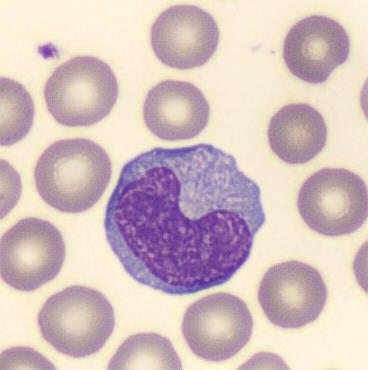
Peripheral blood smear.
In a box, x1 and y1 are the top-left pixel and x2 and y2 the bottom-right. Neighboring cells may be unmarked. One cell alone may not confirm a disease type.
x1=100 y1=138 x2=267 y2=296: hyperbasophilic/activated lymphocyte